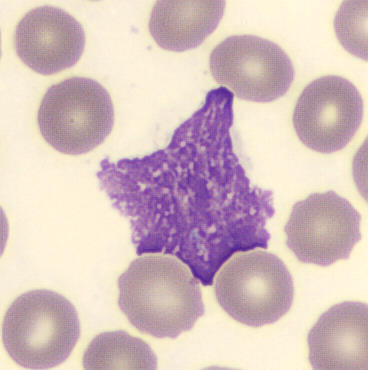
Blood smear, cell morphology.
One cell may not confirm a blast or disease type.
Lysed cell.